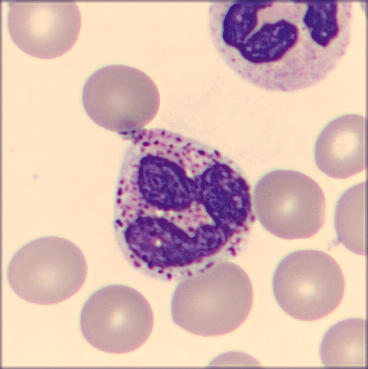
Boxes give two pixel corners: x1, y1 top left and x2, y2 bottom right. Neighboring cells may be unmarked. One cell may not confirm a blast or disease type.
Stained blood film.
Basophil: x1=110 y1=124 x2=254 y2=284
Neutrophil: x1=209 y1=0 x2=354 y2=91